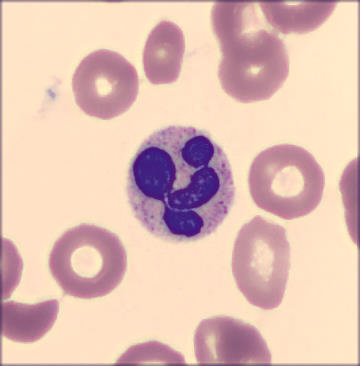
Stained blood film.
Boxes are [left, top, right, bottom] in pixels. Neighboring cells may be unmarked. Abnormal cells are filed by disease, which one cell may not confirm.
Neutrophil: [126, 122, 236, 241]